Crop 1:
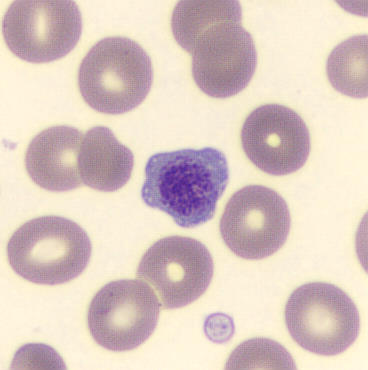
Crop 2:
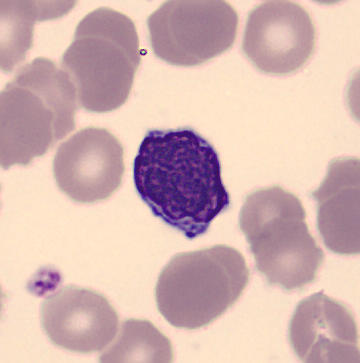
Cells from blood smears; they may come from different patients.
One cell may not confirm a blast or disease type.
Crop 1: giant platelet
Crop 2: Sézary cell